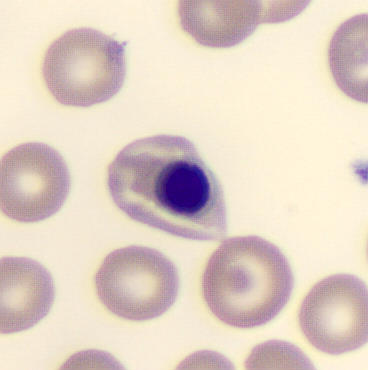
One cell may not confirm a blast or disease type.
Stained blood film.
Erythroblast.